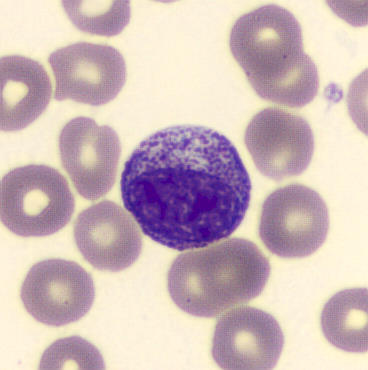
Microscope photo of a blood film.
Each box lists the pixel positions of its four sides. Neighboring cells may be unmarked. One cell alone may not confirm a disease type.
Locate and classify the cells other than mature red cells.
Myelocyte: left=120, top=121, right=254, bottom=253